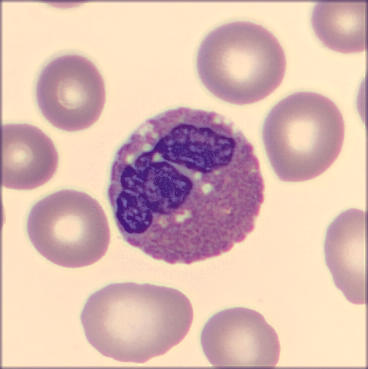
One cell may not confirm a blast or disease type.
Peripheral blood smear.
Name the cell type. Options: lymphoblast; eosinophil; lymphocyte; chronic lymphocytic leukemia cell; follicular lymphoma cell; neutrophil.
Eosinophil.